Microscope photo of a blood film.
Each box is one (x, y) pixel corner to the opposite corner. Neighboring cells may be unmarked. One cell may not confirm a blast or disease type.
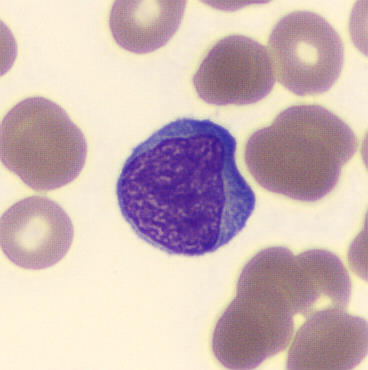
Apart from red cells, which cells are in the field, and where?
Monoblast: (113, 116) to (256, 260)